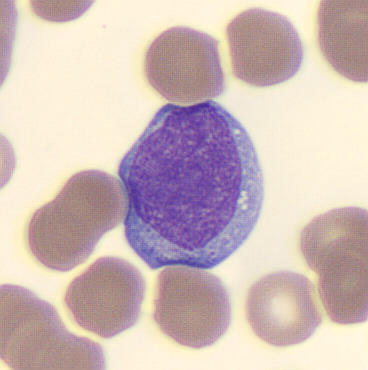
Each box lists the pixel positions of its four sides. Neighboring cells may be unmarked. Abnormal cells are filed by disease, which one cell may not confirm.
Microscope photo of a blood film.
Undifferentiated blast: left=114, top=97, right=269, bottom=273